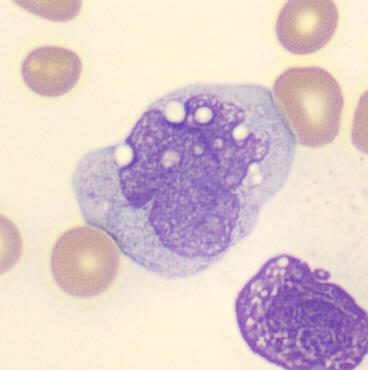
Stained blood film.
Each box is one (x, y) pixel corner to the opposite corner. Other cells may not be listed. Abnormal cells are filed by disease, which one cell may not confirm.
(75, 76) to (295, 283): monocyte
(234, 244) to (336, 370): lysed cell